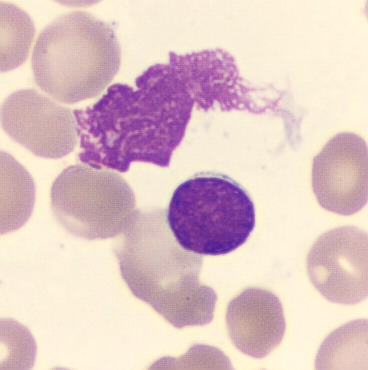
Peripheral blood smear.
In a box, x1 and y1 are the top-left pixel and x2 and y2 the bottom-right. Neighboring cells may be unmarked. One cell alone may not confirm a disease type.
x1=61 y1=34 x2=260 y2=159: lysed cell
x1=165 y1=169 x2=256 y2=256: follicular lymphoma cell